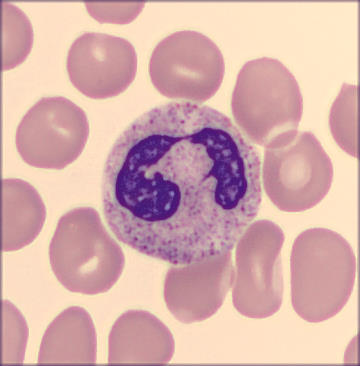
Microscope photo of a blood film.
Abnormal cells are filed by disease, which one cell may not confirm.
Neutrophil.